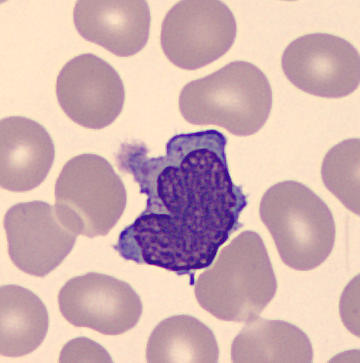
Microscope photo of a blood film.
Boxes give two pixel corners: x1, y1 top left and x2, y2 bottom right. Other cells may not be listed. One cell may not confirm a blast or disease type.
x1=113 y1=128 x2=248 y2=277: hyperbasophilic/activated lymphocyte